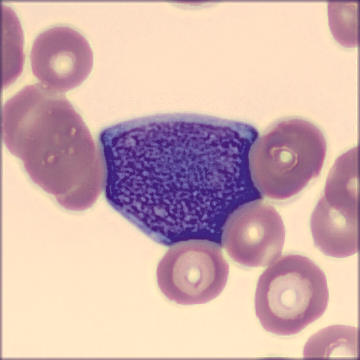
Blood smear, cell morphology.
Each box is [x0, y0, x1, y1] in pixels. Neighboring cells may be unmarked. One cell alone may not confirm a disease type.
Undifferentiated blast: [97, 110, 264, 251]